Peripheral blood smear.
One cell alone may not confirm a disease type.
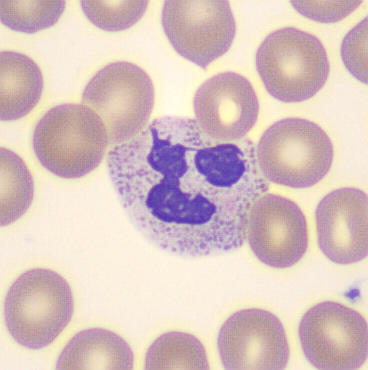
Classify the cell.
This is a neutrophil.